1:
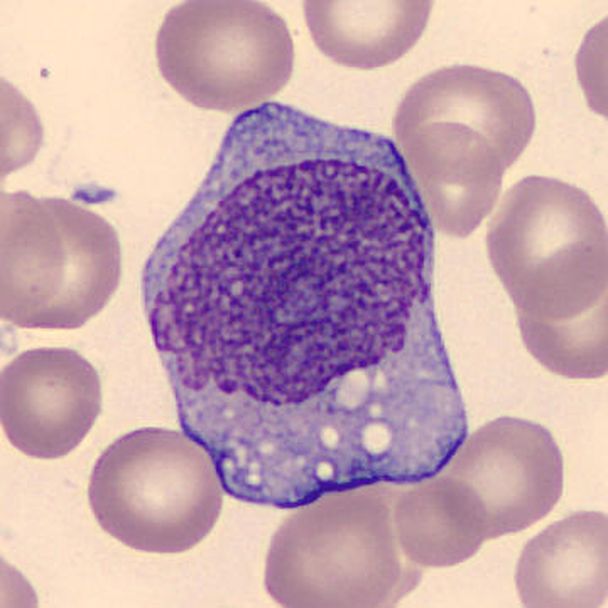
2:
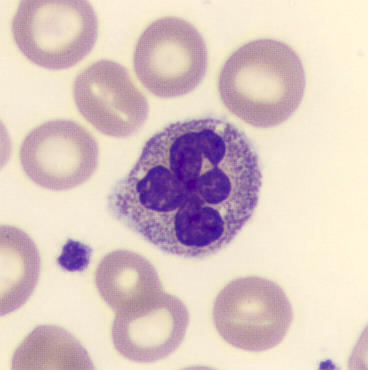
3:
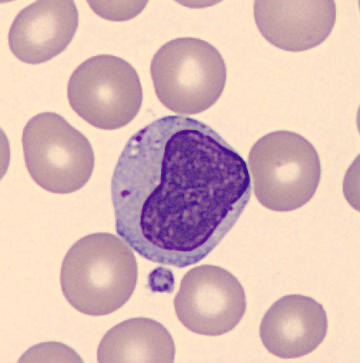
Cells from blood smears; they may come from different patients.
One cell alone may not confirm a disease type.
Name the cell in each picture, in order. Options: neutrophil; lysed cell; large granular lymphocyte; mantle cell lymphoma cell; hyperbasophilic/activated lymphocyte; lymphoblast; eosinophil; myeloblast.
1: myeloblast
2: neutrophil
3: large granular lymphocyte